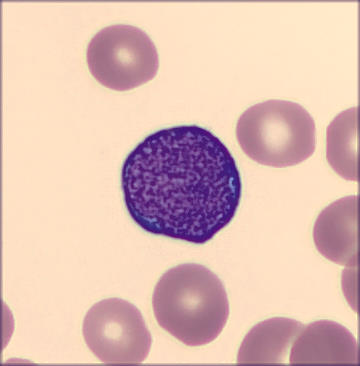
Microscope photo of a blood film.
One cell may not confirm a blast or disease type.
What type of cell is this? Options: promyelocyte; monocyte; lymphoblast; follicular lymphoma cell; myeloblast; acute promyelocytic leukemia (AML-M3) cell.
This is a lymphoblast.